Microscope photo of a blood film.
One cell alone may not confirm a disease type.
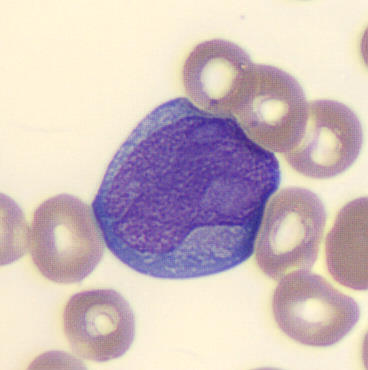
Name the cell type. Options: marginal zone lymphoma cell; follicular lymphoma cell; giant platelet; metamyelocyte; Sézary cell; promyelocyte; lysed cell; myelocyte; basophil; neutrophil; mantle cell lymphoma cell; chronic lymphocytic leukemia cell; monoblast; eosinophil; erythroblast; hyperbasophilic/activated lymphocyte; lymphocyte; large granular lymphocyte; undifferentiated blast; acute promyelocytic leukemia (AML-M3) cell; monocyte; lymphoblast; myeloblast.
The cell is a myeloblast.